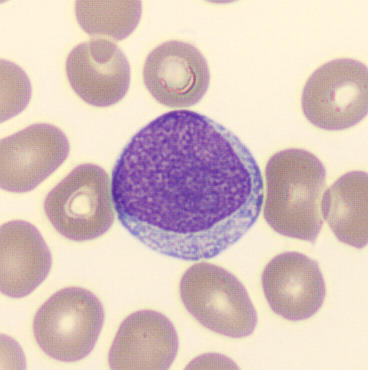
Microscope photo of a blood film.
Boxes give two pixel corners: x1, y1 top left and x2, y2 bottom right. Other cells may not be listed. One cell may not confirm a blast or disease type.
Monoblast: x1=107 y1=108 x2=268 y2=263